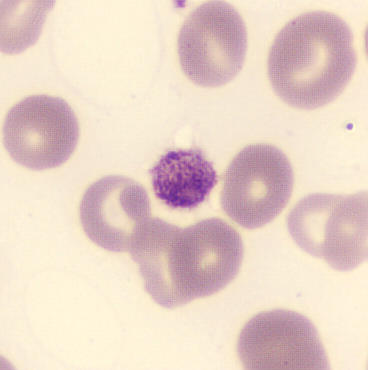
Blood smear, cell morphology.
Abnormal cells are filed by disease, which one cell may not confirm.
Classified as a giant platelet.